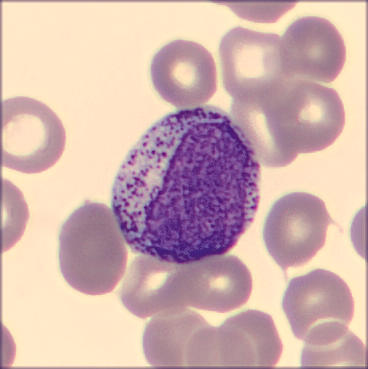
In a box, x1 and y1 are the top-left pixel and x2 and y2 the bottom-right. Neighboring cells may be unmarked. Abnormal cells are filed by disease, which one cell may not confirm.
Stained blood film.
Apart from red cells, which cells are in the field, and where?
Myelocyte: x1=109 y1=106 x2=262 y2=265